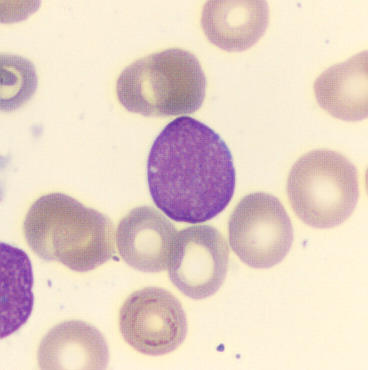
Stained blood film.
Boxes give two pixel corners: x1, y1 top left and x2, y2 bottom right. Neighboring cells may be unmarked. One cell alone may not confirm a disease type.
Lymphoblast: x1=144 y1=115 x2=238 y2=225